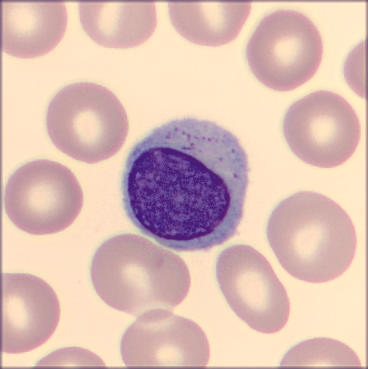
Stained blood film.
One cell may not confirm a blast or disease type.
Cell type: large granular lymphocyte.